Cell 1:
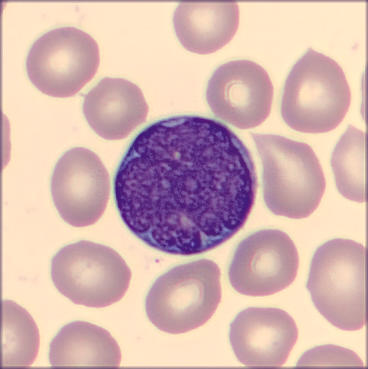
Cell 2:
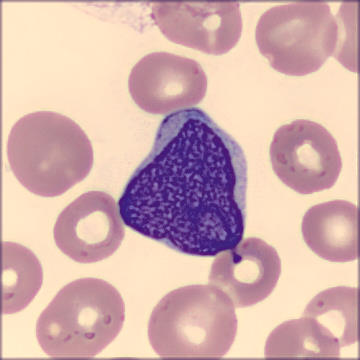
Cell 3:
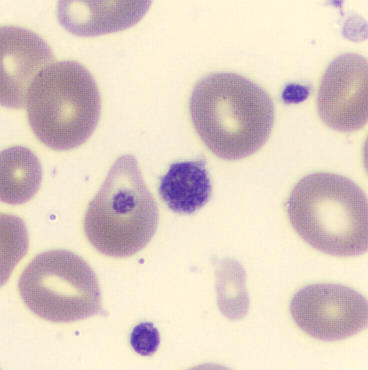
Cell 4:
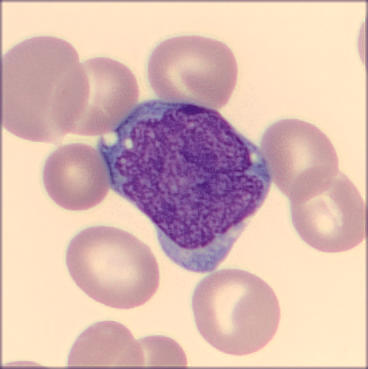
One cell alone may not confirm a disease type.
Separate pictures from peripheral blood smears.
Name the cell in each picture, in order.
Cell 1: lymphoblast
Cell 2: undifferentiated blast
Cell 3: giant platelet
Cell 4: lymphoblast